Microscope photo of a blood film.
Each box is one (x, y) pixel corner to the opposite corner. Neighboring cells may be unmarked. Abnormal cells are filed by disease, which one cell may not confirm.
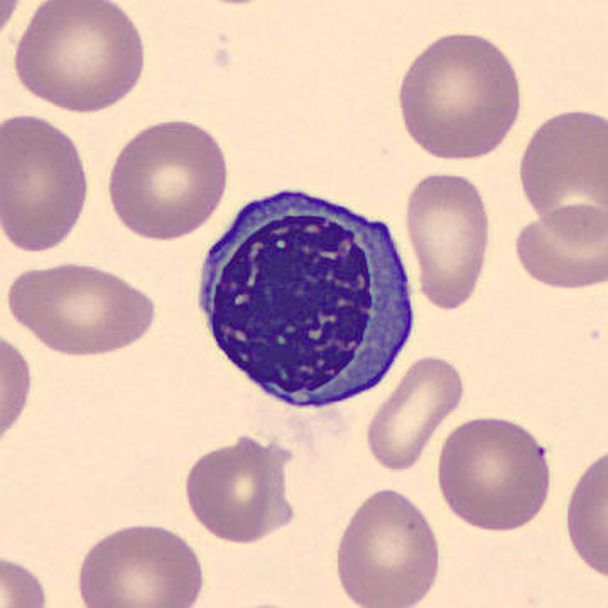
Erythroblast: (199, 184) to (417, 410)